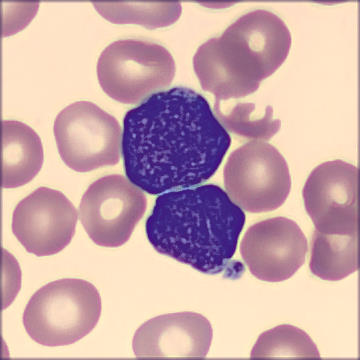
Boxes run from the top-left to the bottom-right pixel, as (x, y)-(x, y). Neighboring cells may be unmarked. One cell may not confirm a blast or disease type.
Peripheral blood smear.
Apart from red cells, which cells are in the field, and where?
Lymphoblast: (120, 85)-(231, 195)
Lymphoblast: (146, 181)-(244, 274)